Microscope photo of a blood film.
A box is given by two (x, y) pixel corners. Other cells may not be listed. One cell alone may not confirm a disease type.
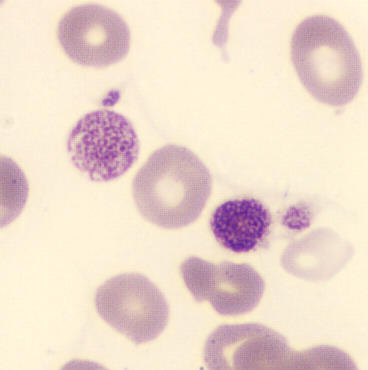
Giant platelet: (64, 109)-(141, 183)
Giant platelet: (177, 165)-(264, 257)